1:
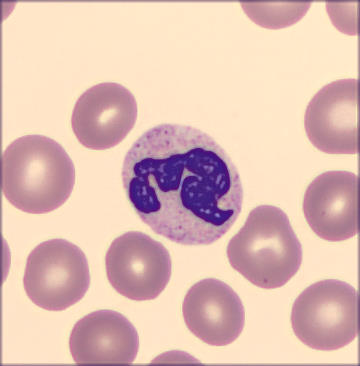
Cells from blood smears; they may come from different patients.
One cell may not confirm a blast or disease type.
Neutrophil.
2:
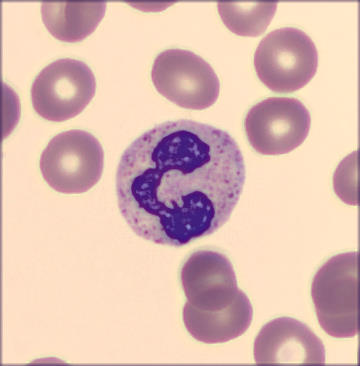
Neutrophil.
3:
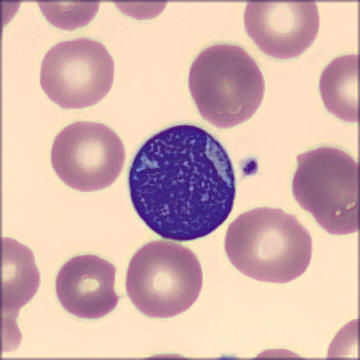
Undifferentiated blast.